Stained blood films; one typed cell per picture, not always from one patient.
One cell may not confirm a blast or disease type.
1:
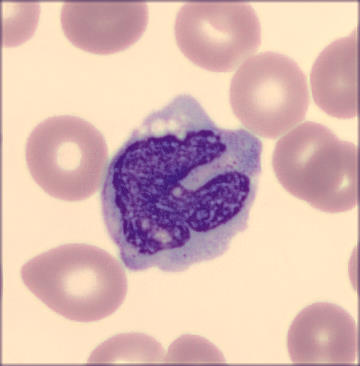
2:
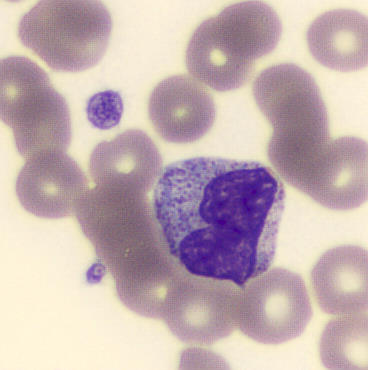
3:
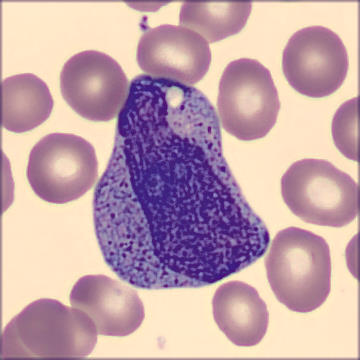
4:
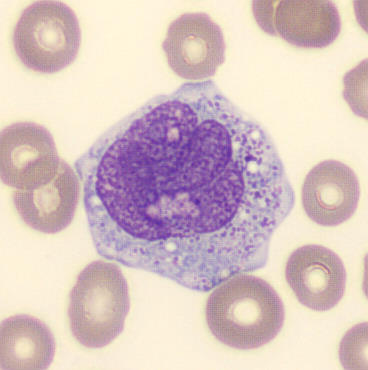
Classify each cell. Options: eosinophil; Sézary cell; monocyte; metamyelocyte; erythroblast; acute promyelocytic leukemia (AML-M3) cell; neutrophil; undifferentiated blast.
1: monocyte
2: metamyelocyte
3: acute promyelocytic leukemia (AML-M3) cell
4: monocyte